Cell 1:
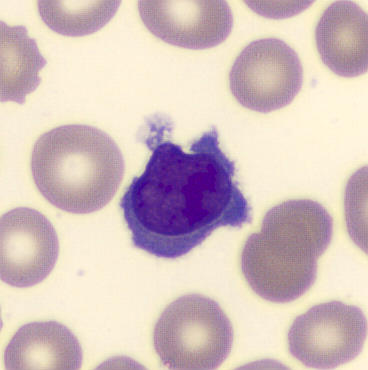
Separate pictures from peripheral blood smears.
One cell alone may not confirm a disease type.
Large granular lymphocyte.
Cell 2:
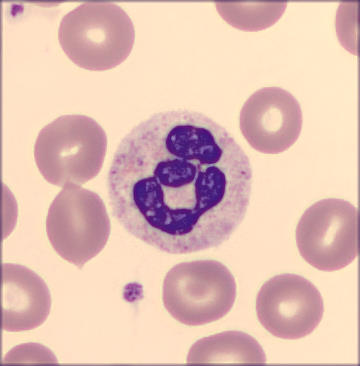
Neutrophil.